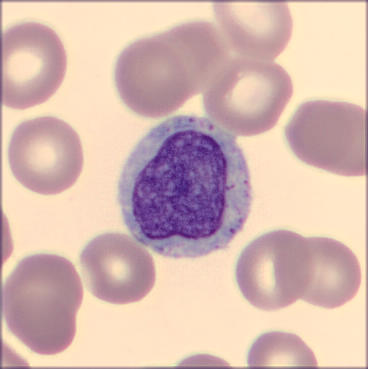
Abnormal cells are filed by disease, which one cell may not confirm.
Blood smear, cell morphology.
Cell type: large granular lymphocyte.